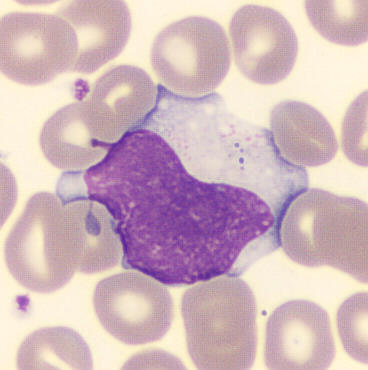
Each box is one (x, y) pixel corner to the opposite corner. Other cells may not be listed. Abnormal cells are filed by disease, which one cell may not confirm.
Blood smear, cell morphology.
(88, 86) to (302, 287): hyperbasophilic/activated lymphocyte